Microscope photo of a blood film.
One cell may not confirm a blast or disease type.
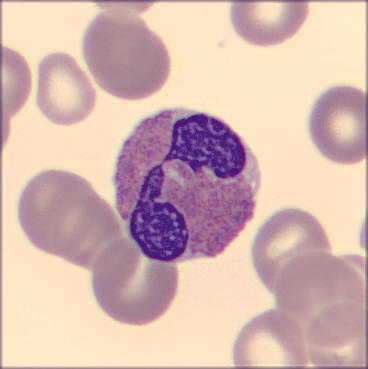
Eosinophil.